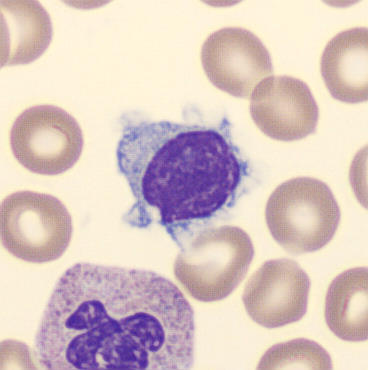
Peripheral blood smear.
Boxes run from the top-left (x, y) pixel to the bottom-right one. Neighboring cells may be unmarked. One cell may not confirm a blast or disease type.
Neutrophil: (34, 257) to (197, 370)